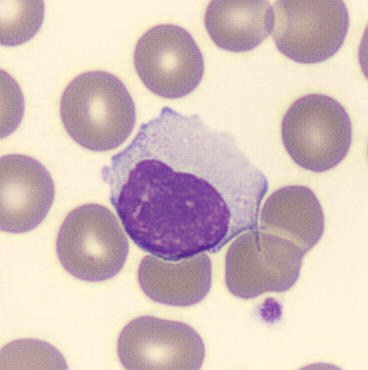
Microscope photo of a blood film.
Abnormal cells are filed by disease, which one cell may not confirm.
Cell type: large granular lymphocyte.